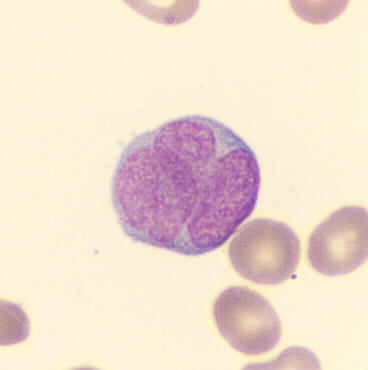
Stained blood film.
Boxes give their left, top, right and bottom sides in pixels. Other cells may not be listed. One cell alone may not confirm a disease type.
Acute promyelocytic leukemia (AML-M3) cell: left=109, top=113, right=264, bottom=260